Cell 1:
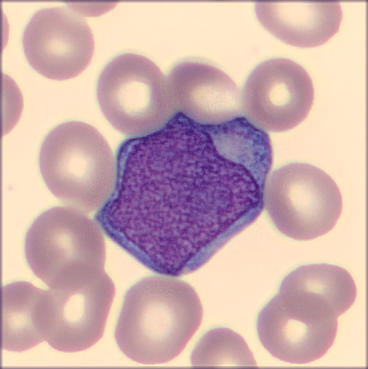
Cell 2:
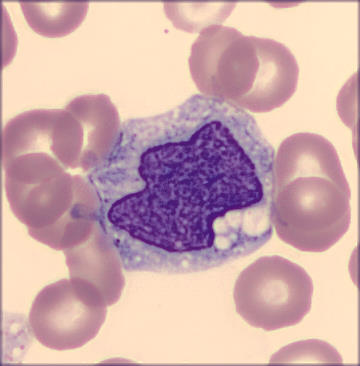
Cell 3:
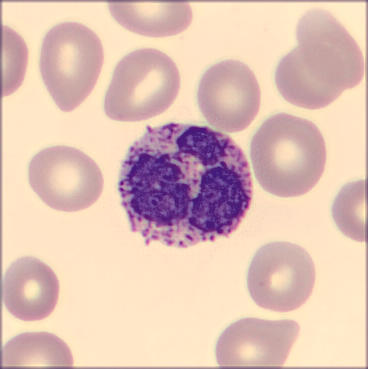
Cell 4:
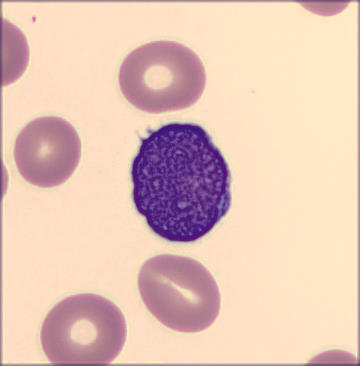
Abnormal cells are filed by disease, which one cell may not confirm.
Separate pictures from peripheral blood smears.
Cell 1: myeloblast
Cell 2: monocyte
Cell 3: basophil
Cell 4: lymphoblast